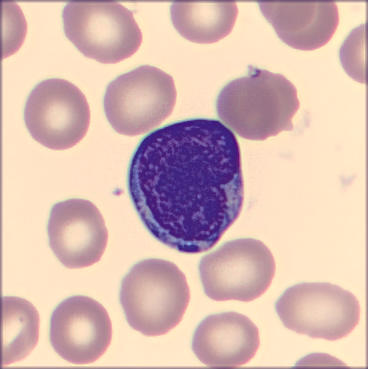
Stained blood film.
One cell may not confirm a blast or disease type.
Lymphoblast.